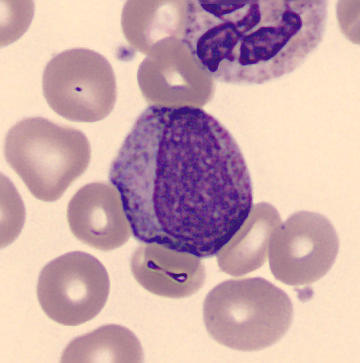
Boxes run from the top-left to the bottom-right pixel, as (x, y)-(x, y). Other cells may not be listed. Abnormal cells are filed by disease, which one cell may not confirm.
Microscope photo of a blood film.
Myelocyte: (108, 103)-(254, 257)